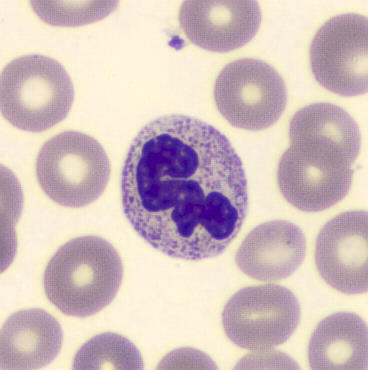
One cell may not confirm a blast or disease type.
Stained blood film.
Classified as a neutrophil.